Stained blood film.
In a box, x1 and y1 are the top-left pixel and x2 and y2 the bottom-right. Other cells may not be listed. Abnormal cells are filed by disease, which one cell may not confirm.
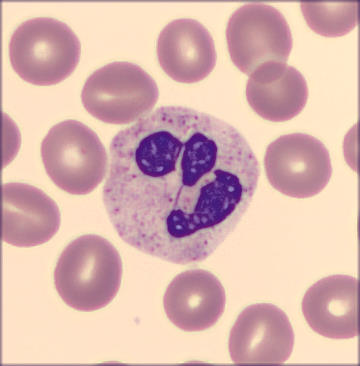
Neutrophil: x1=101 y1=105 x2=258 y2=265